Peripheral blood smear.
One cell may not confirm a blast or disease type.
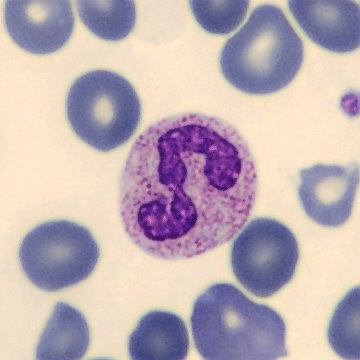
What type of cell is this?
Neutrophil.